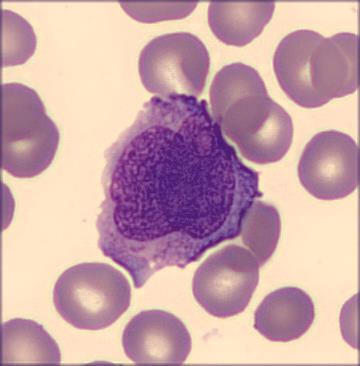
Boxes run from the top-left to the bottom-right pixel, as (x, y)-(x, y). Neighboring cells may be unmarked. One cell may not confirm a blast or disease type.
Peripheral blood smear.
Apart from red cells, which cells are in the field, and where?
Acute promyelocytic leukemia (AML-M3) cell: (93, 91)-(257, 289)